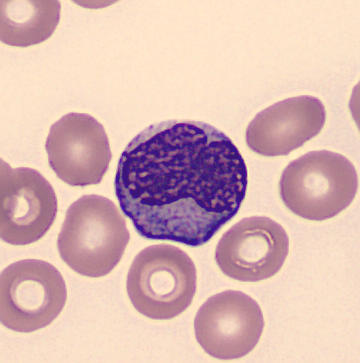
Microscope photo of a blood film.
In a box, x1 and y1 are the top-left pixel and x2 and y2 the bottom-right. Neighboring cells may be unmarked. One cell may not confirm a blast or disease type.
x1=112 y1=117 x2=249 y2=247: metamyelocyte